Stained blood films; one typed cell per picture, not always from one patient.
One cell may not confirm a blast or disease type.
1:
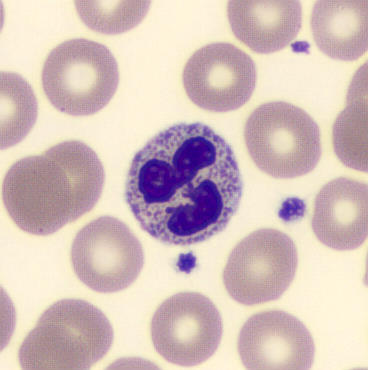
Neutrophil.
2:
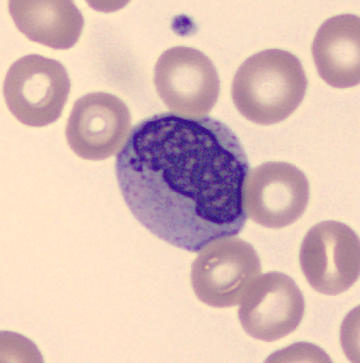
Metamyelocyte.
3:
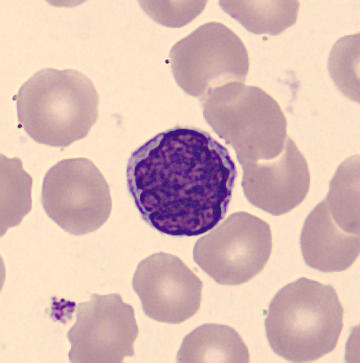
Sézary cell.
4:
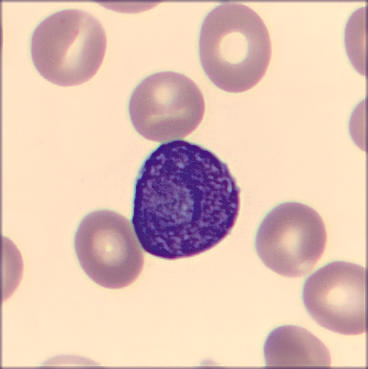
Lymphoblast.
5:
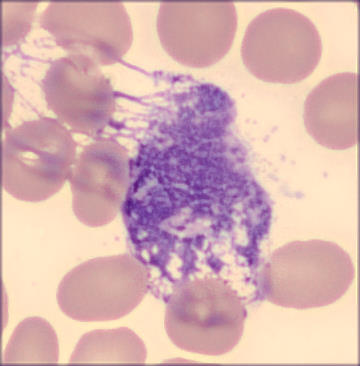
Lysed cell.
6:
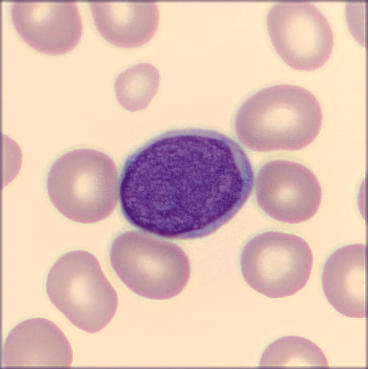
Sézary cell.